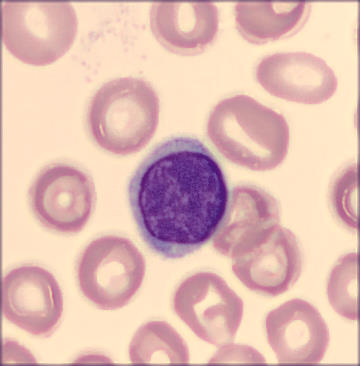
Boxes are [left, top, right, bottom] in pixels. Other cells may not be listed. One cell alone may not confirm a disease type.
Microscope photo of a blood film.
Chronic lymphocytic leukemia cell: [127, 135, 229, 259]